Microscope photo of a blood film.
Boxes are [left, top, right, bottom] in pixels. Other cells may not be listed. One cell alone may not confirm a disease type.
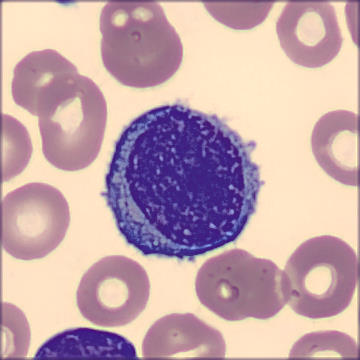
[101, 100, 263, 262]: mantle cell lymphoma cell